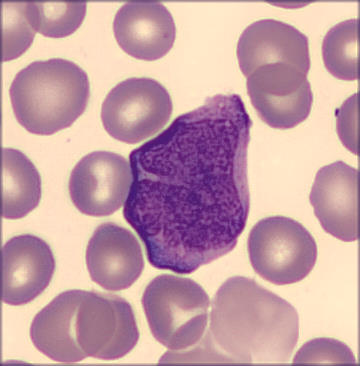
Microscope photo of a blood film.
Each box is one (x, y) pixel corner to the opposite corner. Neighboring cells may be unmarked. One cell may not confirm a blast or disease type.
(121, 94) to (254, 273): acute promyelocytic leukemia (AML-M3) cell